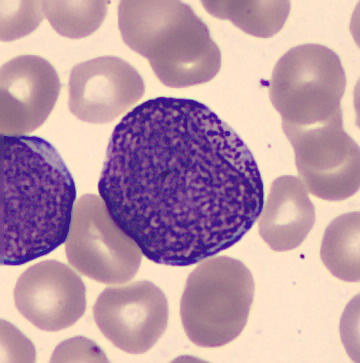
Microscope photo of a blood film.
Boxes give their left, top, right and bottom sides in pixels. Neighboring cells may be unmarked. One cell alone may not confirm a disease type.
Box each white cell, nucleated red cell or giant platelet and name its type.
Lymphocyte: left=0, top=123, right=81, bottom=272
Myelocyte: left=95, top=96, right=266, bottom=268